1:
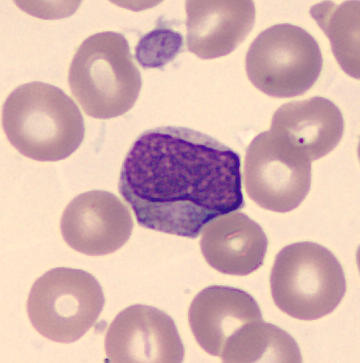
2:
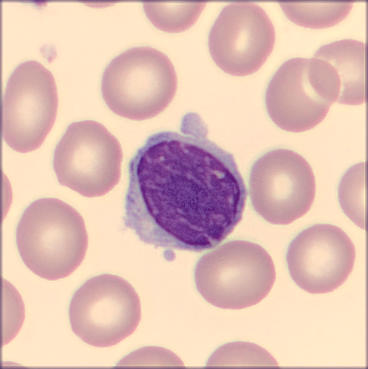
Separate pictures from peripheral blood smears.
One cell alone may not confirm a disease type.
1: metamyelocyte
2: lymphocyte